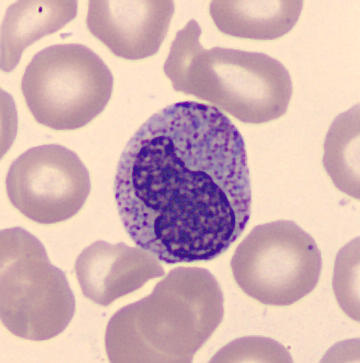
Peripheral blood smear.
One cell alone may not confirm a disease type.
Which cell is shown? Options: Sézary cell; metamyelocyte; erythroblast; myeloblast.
This is a metamyelocyte.